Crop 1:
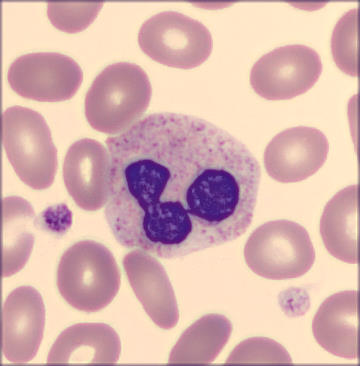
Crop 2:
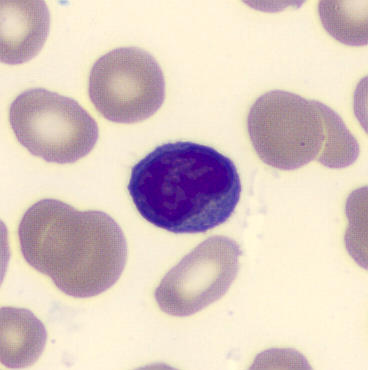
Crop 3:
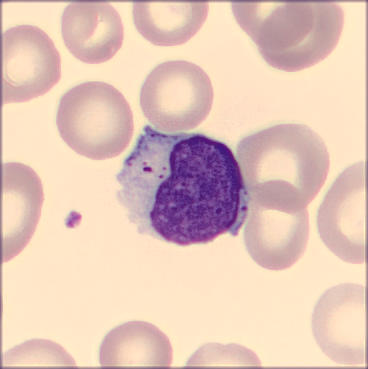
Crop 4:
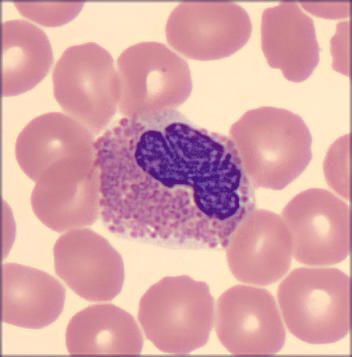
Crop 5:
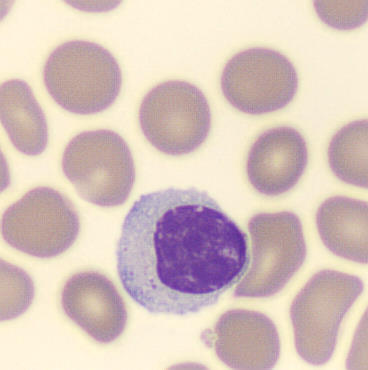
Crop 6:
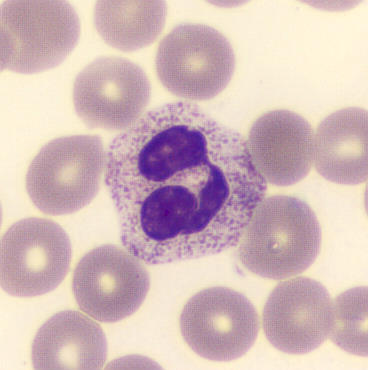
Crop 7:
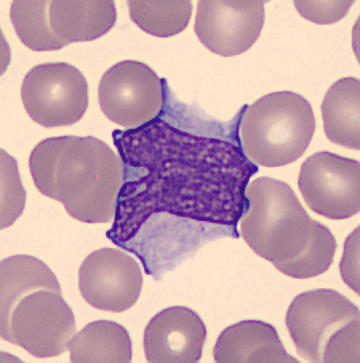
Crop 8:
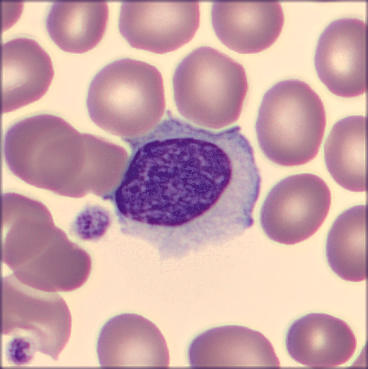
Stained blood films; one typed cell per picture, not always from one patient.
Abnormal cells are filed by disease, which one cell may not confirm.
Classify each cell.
Crop 1: neutrophil
Crop 2: lymphocyte
Crop 3: large granular lymphocyte
Crop 4: eosinophil
Crop 5: large granular lymphocyte
Crop 6: neutrophil
Crop 7: hyperbasophilic/activated lymphocyte
Crop 8: hyperbasophilic/activated lymphocyte